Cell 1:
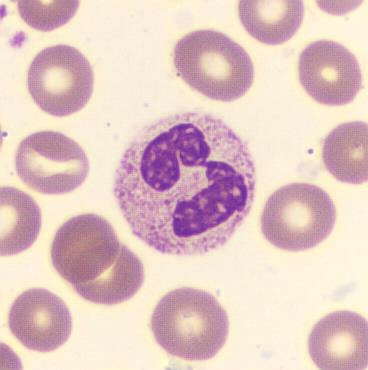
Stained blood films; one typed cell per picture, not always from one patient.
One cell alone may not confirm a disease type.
Neutrophil.
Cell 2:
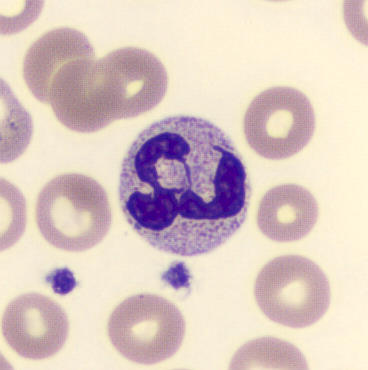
Neutrophil.
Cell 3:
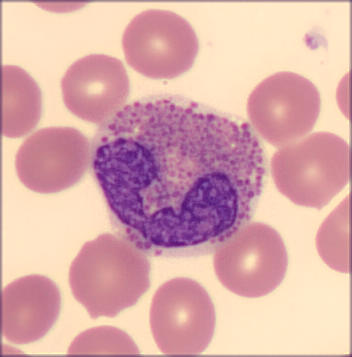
Eosinophil.